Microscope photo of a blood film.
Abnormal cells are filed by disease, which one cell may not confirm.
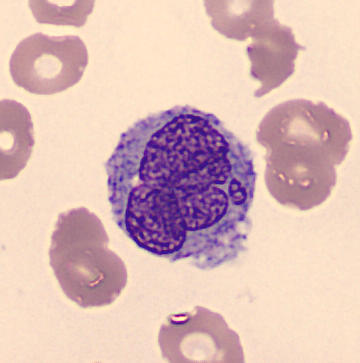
Monoblast.